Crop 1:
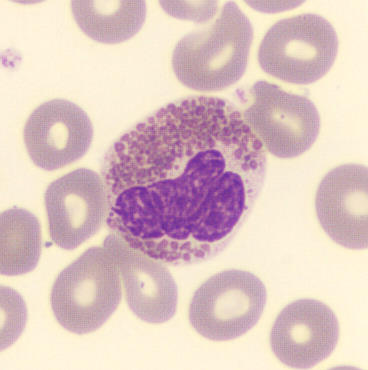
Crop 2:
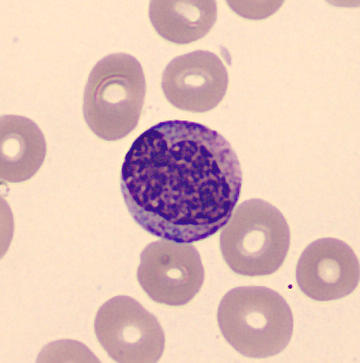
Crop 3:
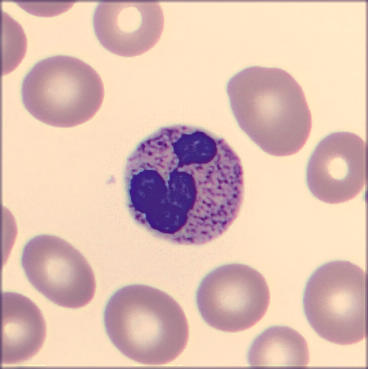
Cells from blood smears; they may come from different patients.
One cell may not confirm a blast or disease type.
Crop 1: eosinophil
Crop 2: myelocyte
Crop 3: neutrophil